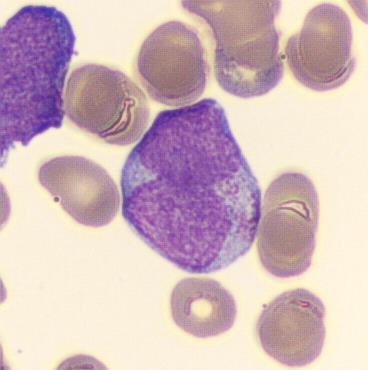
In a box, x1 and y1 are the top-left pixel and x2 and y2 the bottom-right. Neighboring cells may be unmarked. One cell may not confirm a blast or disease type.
Blood smear, cell morphology.
x1=116 y1=97 x2=264 y2=276: acute promyelocytic leukemia (AML-M3) cell